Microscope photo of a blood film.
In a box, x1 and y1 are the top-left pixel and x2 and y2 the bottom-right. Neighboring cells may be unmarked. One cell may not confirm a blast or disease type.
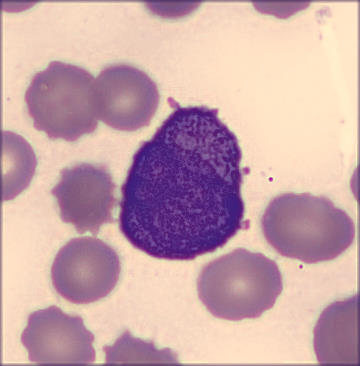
x1=118 y1=105 x2=247 y2=261: acute promyelocytic leukemia (AML-M3) cell